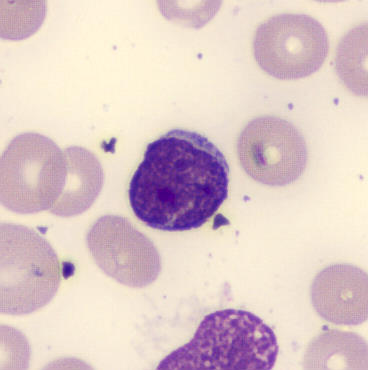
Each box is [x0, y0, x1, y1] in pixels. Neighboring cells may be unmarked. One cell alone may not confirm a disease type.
Blood smear, cell morphology.
Lymphoblast: [127, 125, 231, 233]